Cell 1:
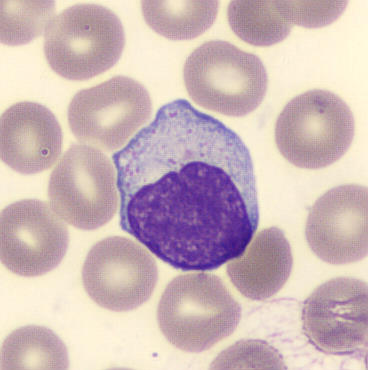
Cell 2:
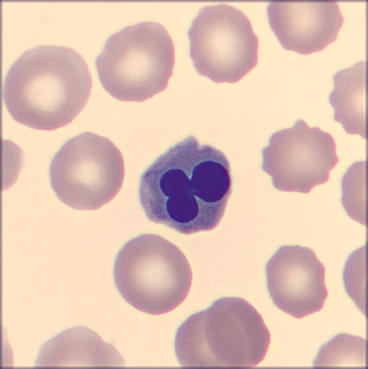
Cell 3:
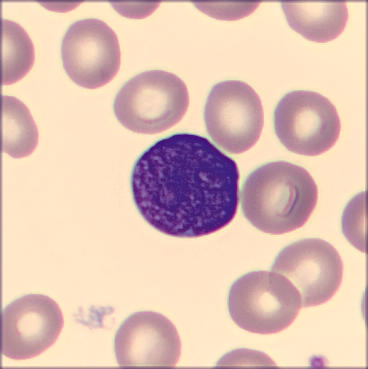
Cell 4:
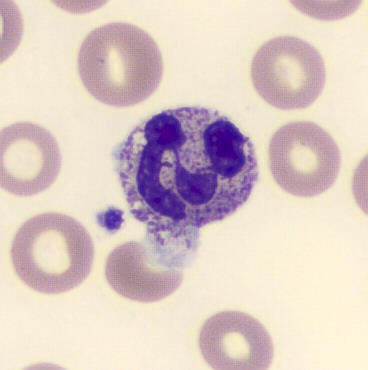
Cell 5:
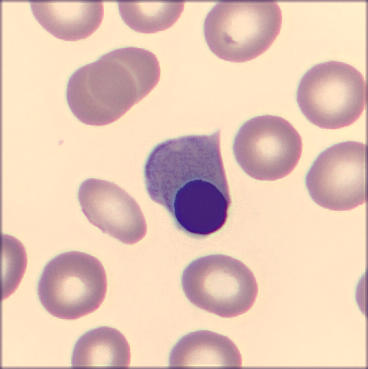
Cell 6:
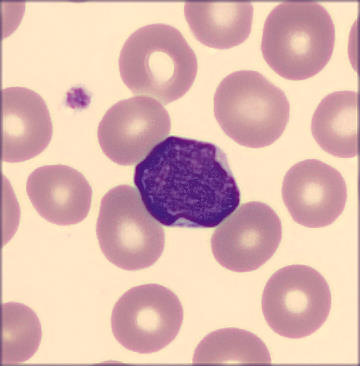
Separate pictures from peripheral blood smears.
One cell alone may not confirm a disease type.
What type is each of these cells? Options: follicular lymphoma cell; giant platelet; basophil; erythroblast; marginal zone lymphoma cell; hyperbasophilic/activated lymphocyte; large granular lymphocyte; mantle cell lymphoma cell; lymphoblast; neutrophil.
Cell 1: hyperbasophilic/activated lymphocyte
Cell 2: erythroblast
Cell 3: lymphoblast
Cell 4: neutrophil
Cell 5: erythroblast
Cell 6: follicular lymphoma cell